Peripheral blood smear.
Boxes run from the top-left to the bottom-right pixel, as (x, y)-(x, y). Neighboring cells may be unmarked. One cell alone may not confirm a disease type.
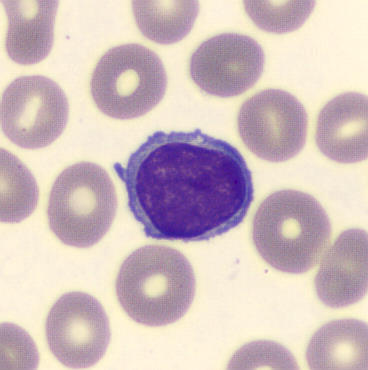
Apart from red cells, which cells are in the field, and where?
Lymphocyte: (120, 125)-(256, 244)